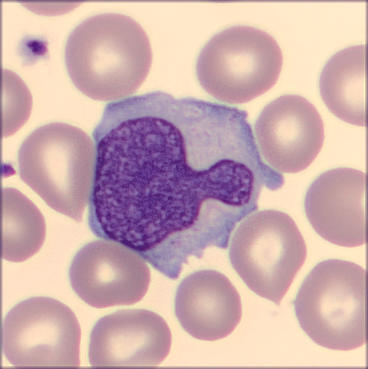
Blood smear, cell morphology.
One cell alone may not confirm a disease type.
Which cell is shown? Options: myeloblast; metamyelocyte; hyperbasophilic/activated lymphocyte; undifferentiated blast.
This is a hyperbasophilic/activated lymphocyte.